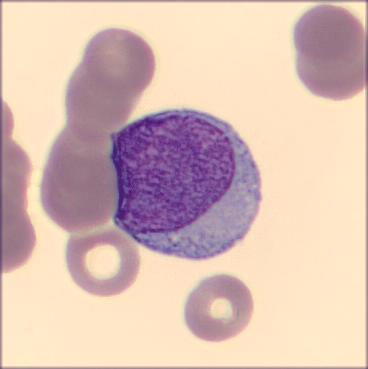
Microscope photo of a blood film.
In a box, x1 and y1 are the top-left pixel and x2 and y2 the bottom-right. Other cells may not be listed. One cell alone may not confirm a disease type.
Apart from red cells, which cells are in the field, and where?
Myeloblast: x1=107 y1=105 x2=263 y2=259